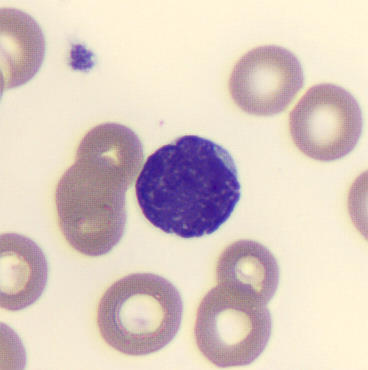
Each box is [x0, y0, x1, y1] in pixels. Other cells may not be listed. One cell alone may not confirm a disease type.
Microscope photo of a blood film.
[134, 133, 243, 241]: lymphoblast